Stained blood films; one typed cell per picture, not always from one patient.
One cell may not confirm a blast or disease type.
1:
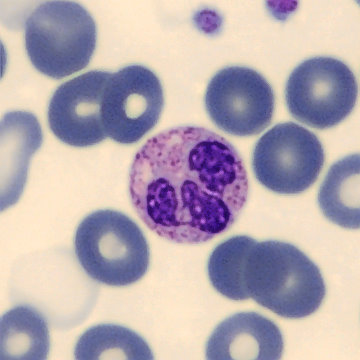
Neutrophil.
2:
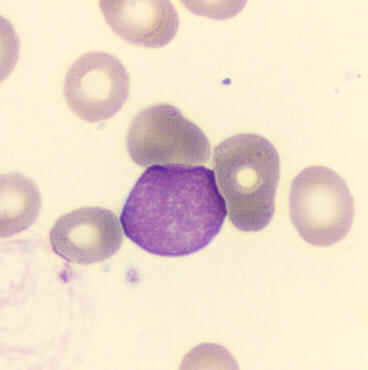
Lymphoblast.